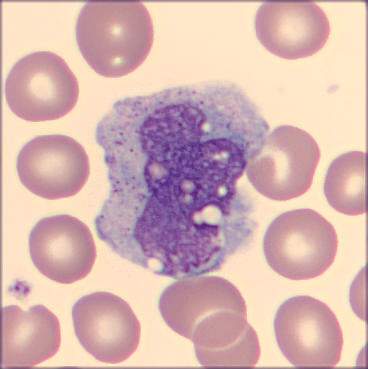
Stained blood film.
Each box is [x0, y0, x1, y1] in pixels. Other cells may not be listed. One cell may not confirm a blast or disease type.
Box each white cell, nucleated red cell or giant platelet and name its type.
Monocyte: [92, 81, 266, 280]